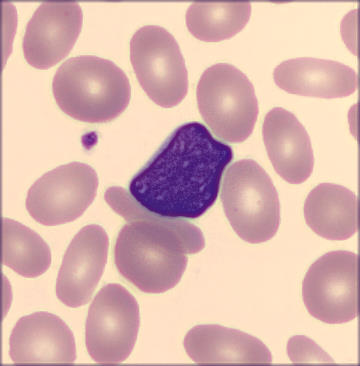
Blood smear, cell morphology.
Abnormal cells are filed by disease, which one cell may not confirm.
Lymphoblast.